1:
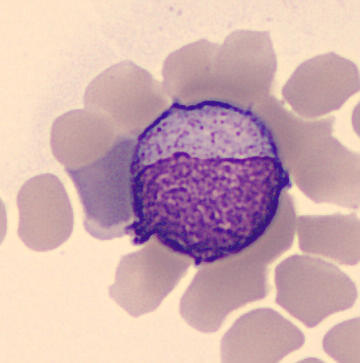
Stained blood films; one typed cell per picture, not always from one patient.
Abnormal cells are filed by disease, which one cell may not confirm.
Myelocyte.
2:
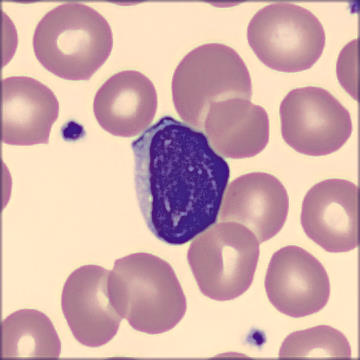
Chronic lymphocytic leukemia cell.
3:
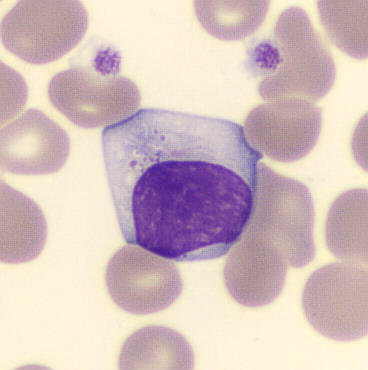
Hyperbasophilic/activated lymphocyte.
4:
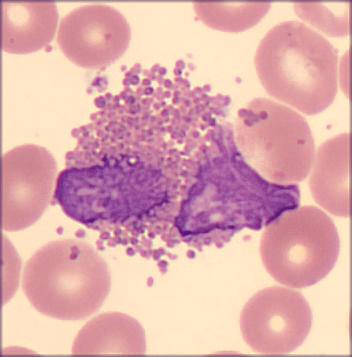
Eosinophil.
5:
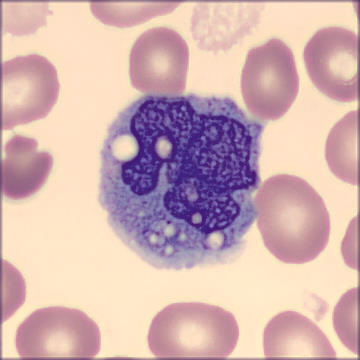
Monocyte.
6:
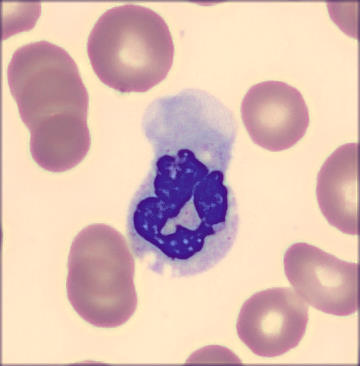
Neutrophil.